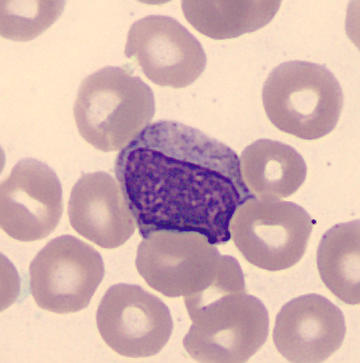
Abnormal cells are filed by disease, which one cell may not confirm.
Blood smear, cell morphology.
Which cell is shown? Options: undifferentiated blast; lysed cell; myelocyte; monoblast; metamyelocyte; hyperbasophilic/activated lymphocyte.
Myelocyte.